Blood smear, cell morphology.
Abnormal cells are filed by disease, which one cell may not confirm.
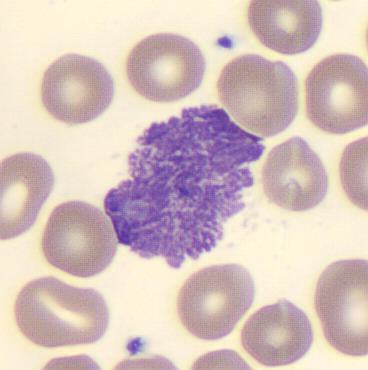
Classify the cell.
Lysed cell.